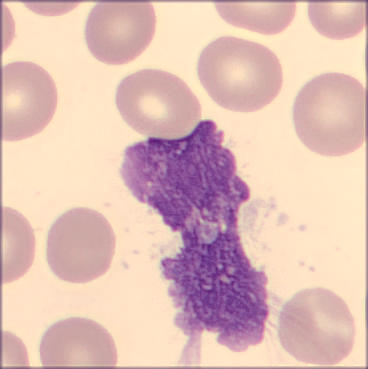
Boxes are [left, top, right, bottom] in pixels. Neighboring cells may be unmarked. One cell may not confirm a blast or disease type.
Peripheral blood smear.
Lysed cell: [120, 119, 267, 353]